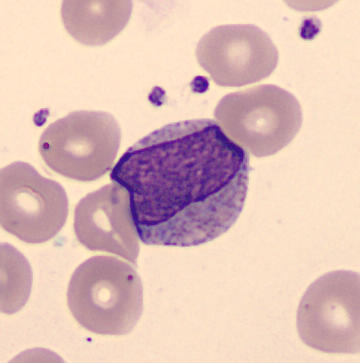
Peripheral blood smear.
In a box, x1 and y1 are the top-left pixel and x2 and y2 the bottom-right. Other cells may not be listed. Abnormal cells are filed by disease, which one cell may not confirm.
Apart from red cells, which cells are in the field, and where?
Metamyelocyte: x1=107 y1=117 x2=252 y2=250